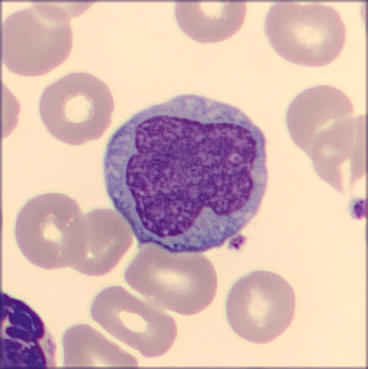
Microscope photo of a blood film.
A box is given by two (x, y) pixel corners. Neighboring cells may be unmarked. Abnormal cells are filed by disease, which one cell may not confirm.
(100, 91)-(270, 255): monocyte